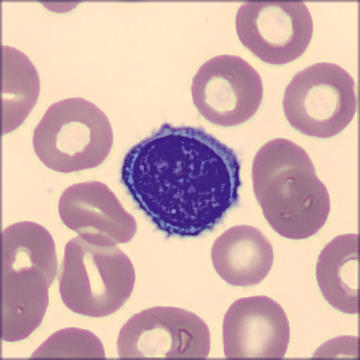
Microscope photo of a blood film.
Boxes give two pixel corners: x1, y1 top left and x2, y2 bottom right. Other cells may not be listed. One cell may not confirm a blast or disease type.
Lymphocyte: x1=120 y1=123 x2=243 y2=239